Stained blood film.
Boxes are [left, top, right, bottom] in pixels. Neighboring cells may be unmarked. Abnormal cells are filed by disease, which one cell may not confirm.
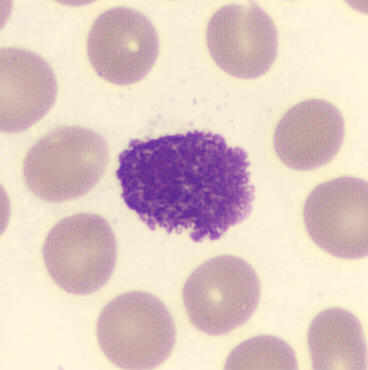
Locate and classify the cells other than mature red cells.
Lysed cell: [113, 123, 256, 242]